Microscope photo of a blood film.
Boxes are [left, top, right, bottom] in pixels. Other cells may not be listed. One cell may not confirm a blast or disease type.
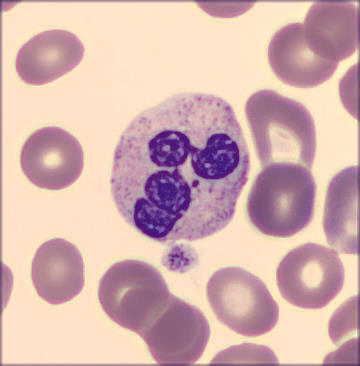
Neutrophil: [109, 91, 251, 245]